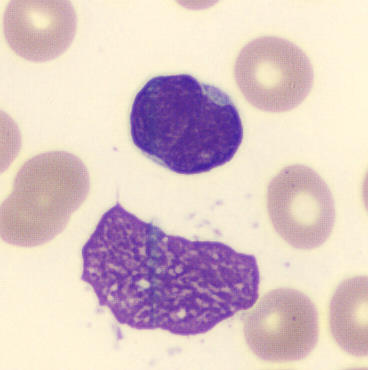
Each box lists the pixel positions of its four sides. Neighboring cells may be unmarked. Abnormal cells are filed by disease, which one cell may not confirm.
Peripheral blood smear.
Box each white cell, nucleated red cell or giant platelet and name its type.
Lysed cell: left=79, top=199, right=261, bottom=336
Mantle cell lymphoma cell: left=128, top=68, right=244, bottom=175